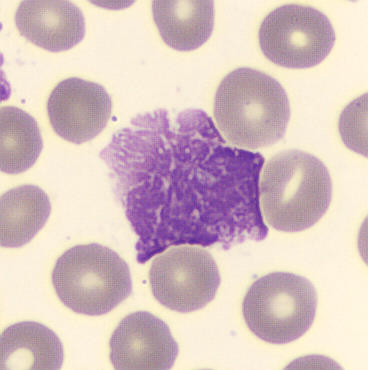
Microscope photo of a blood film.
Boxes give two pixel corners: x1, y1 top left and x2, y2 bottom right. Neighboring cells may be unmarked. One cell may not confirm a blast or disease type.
x1=99 y1=105 x2=271 y2=266: lysed cell